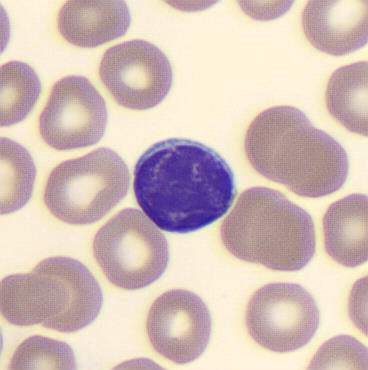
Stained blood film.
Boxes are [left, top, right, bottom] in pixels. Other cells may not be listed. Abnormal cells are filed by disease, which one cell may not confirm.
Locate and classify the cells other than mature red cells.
Chronic lymphocytic leukemia cell: [131, 133, 238, 234]